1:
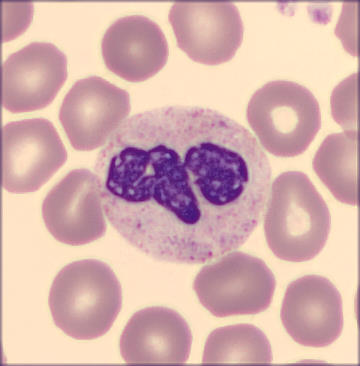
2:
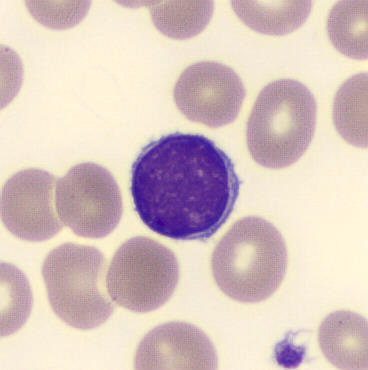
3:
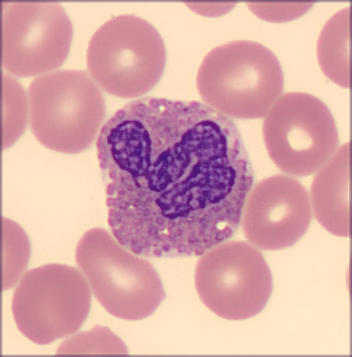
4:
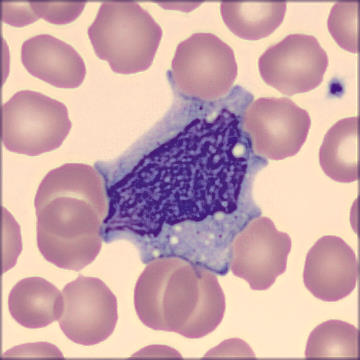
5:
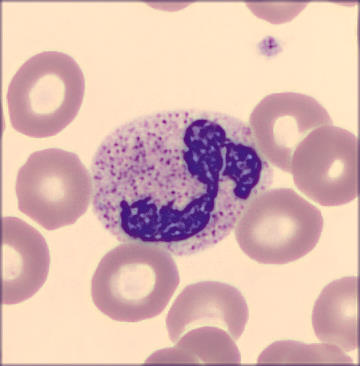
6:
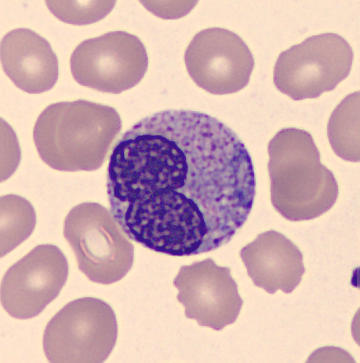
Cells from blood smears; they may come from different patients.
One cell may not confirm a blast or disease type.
1: neutrophil
2: marginal zone lymphoma cell
3: eosinophil
4: monocyte
5: neutrophil
6: metamyelocyte